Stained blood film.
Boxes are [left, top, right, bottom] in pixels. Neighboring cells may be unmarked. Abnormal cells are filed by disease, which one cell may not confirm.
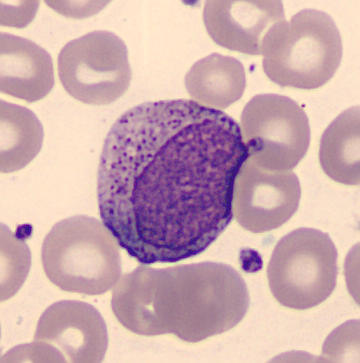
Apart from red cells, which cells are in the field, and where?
Myelocyte: [95, 96, 247, 266]